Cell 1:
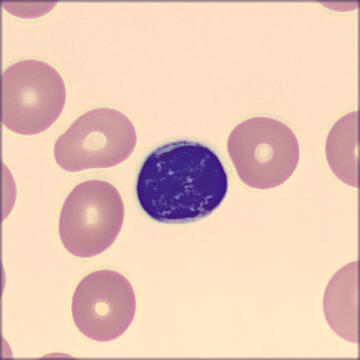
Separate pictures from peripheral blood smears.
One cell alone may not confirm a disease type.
Chronic lymphocytic leukemia cell.
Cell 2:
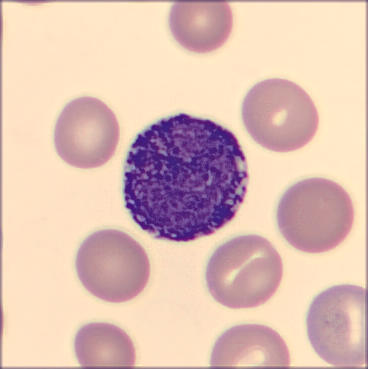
Basophil.
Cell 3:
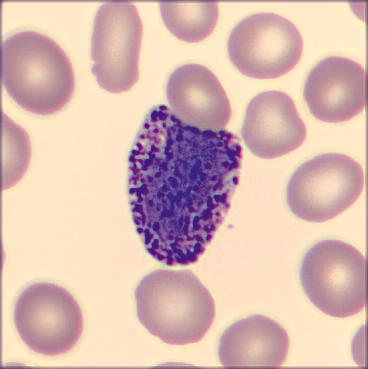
Basophil.